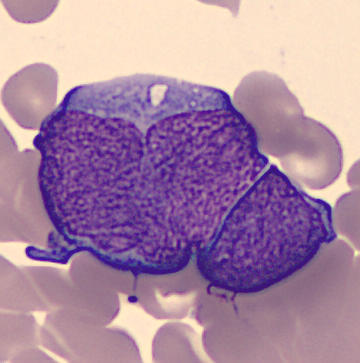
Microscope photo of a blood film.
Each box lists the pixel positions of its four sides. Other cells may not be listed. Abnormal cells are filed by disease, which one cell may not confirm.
left=205, top=155, right=333, bottom=297: undifferentiated blast